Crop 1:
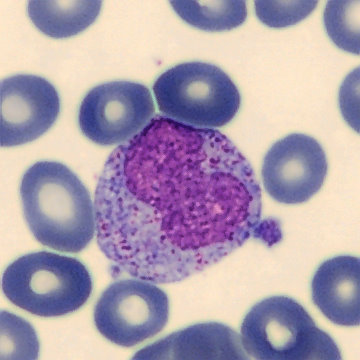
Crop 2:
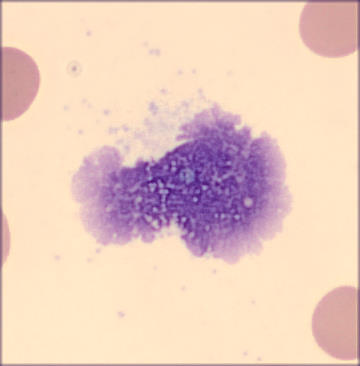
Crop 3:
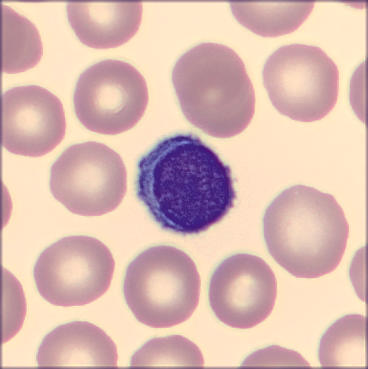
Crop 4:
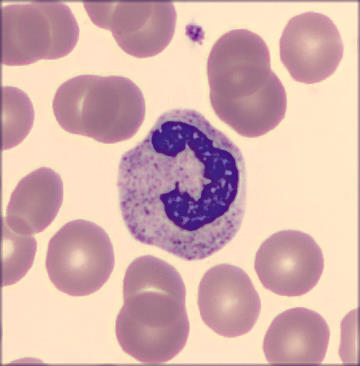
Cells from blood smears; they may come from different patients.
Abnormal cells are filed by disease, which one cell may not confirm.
Crop 1: metamyelocyte
Crop 2: lysed cell
Crop 3: lymphocyte
Crop 4: neutrophil